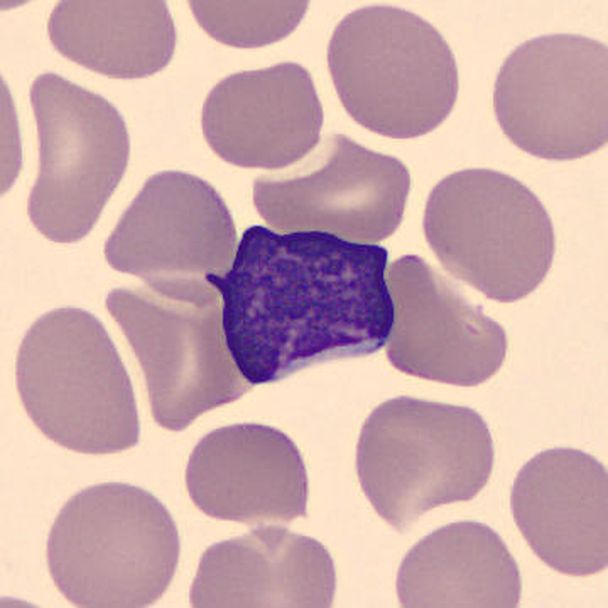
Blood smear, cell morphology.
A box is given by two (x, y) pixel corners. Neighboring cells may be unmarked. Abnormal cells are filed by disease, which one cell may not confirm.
Chronic lymphocytic leukemia cell: (217, 223)-(393, 383)